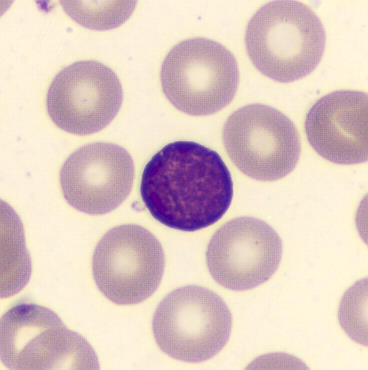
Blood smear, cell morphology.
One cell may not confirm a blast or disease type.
This is a lymphocyte.